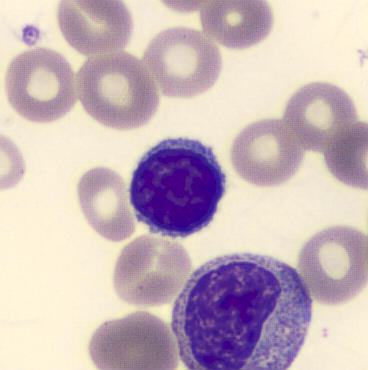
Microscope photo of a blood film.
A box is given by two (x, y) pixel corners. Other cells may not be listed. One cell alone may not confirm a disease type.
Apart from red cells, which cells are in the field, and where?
Myelocyte: (106, 250)-(300, 370)
Lymphocyte: (127, 134)-(228, 238)